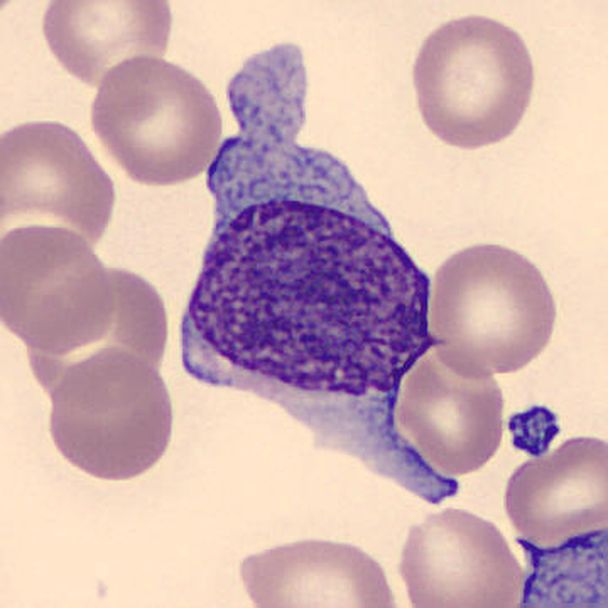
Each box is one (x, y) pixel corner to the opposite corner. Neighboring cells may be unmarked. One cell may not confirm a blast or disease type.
Microscope photo of a blood film.
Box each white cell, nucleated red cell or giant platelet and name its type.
Myeloblast: (180, 131) to (436, 500)